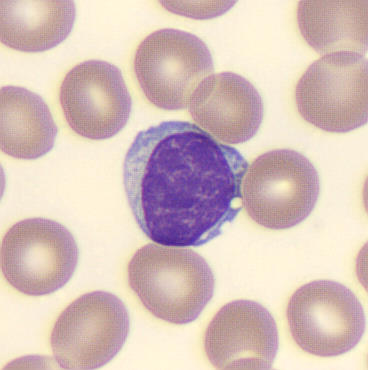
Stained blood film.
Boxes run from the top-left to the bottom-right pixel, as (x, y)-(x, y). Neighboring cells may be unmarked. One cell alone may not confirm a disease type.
Chronic lymphocytic leukemia cell: (120, 116)-(250, 249)